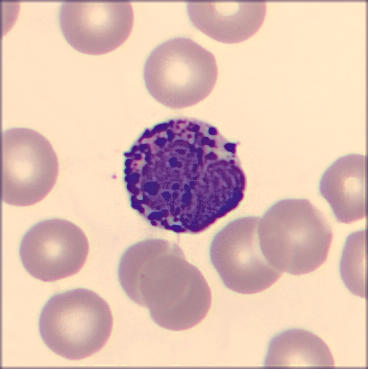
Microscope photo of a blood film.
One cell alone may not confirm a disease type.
This is a basophil.